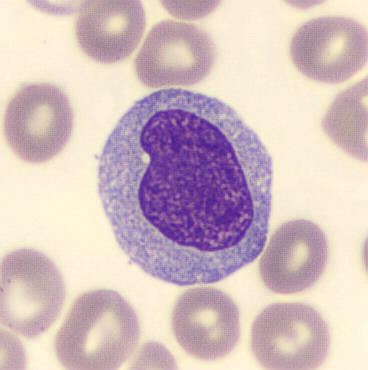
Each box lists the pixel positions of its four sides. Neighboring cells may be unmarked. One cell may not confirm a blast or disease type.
Blood smear, cell morphology.
left=97, top=86, right=273, bottom=289: monocyte